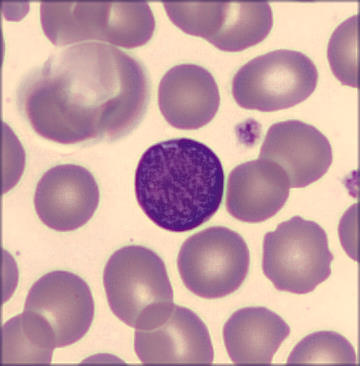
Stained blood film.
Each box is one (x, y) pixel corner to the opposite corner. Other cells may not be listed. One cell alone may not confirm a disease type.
(131, 134) to (224, 232): follicular lymphoma cell